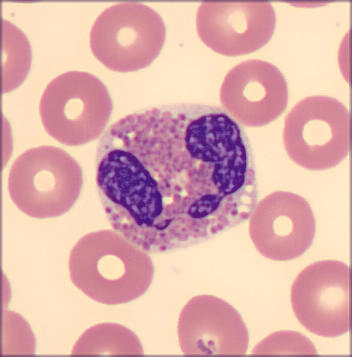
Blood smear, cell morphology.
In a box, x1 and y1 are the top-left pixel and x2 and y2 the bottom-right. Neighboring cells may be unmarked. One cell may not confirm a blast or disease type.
x1=94 y1=98 x2=259 y2=253: eosinophil